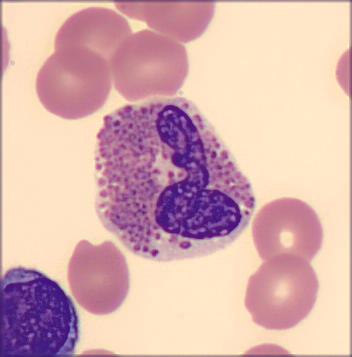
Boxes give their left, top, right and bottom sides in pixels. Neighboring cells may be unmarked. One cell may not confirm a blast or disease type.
Stained blood film.
left=92, top=94, right=255, bottom=264: eosinophil